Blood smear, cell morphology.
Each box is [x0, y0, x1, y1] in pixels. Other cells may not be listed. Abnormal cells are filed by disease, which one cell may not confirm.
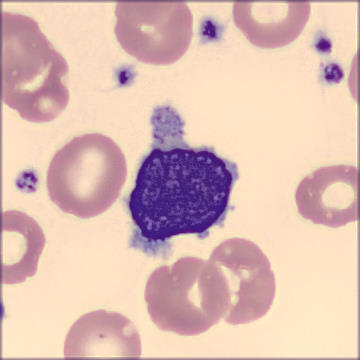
Large granular lymphocyte: [126, 135, 239, 258]